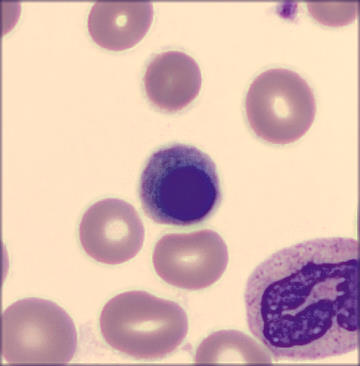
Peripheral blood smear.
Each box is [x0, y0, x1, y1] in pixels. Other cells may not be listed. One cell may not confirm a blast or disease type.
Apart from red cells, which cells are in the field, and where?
Erythroblast: [136, 143, 222, 226]
Neutrophil: [242, 233, 359, 363]